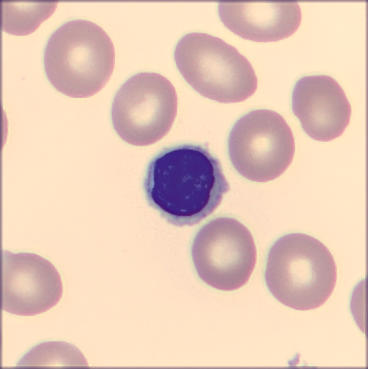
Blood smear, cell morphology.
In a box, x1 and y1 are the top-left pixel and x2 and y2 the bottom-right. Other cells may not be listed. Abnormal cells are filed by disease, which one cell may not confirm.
x1=140 y1=142 x2=229 y2=228: erythroblast